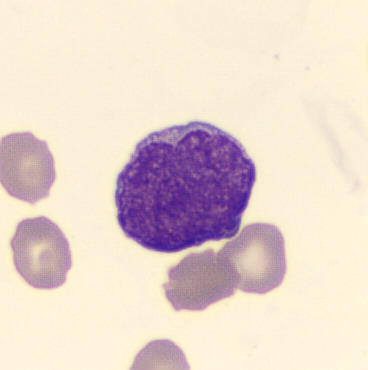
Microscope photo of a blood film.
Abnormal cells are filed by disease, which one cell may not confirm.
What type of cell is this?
Acute promyelocytic leukemia (AML-M3) cell.